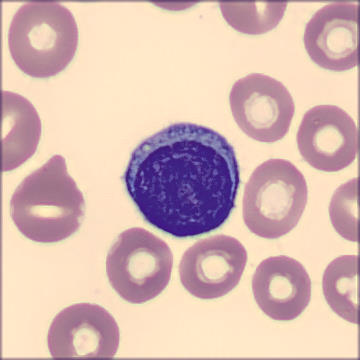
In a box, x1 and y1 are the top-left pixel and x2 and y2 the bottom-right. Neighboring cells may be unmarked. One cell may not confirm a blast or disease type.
Peripheral blood smear.
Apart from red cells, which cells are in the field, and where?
Mantle cell lymphoma cell: x1=121 y1=118 x2=239 y2=236